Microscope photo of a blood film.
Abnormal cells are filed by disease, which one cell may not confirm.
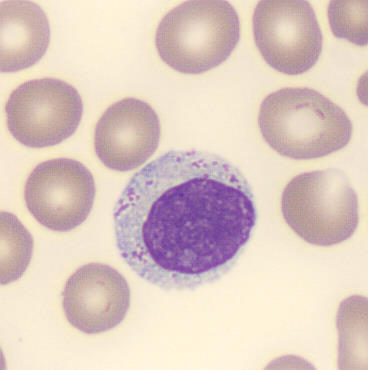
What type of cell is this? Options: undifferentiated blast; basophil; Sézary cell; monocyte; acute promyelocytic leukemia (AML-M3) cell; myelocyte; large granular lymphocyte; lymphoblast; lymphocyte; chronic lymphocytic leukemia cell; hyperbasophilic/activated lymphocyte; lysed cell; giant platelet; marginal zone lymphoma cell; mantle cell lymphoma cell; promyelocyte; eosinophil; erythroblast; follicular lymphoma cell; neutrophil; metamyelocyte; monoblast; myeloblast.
Large granular lymphocyte.